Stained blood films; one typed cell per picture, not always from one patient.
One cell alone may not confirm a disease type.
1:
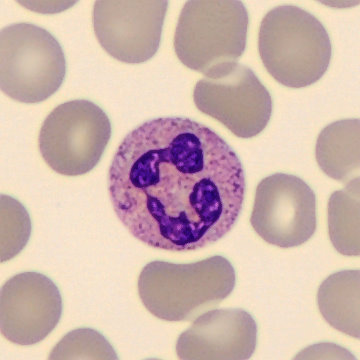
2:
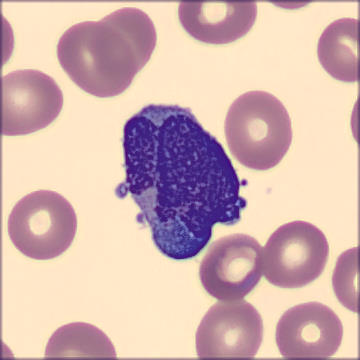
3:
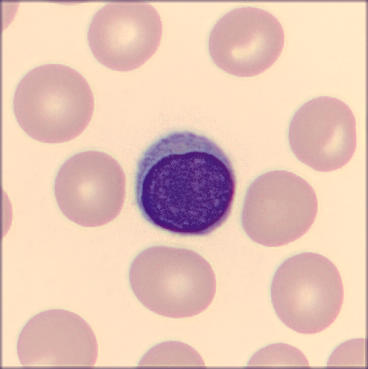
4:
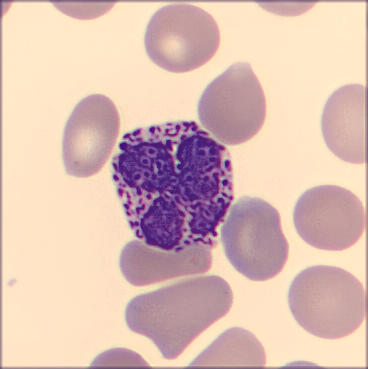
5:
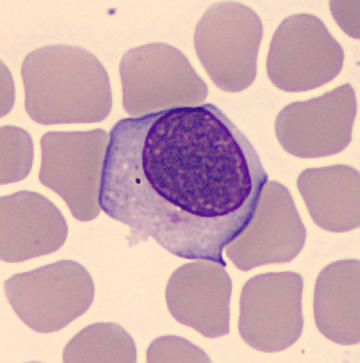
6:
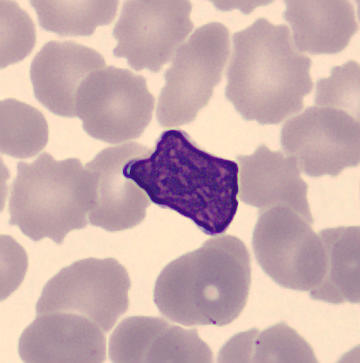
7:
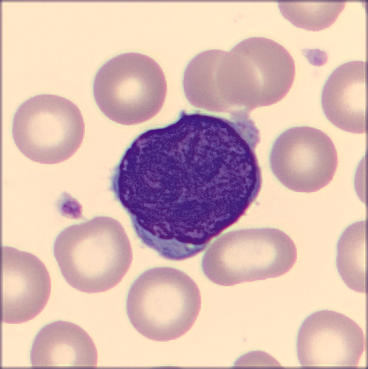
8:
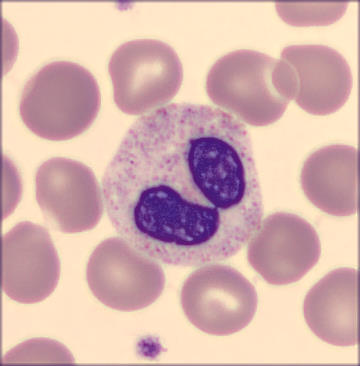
1: neutrophil
2: acute promyelocytic leukemia (AML-M3) cell
3: lymphocyte
4: basophil
5: hyperbasophilic/activated lymphocyte
6: follicular lymphoma cell
7: Sézary cell
8: neutrophil